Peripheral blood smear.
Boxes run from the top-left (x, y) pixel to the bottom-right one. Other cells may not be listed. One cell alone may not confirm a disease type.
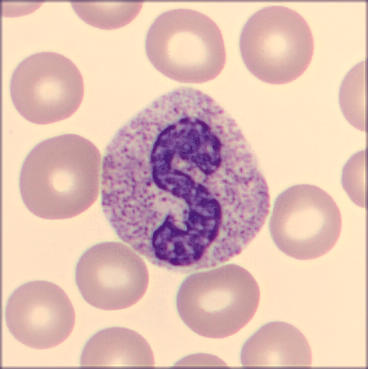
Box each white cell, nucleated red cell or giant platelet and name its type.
Neutrophil: (98, 86) to (269, 273)